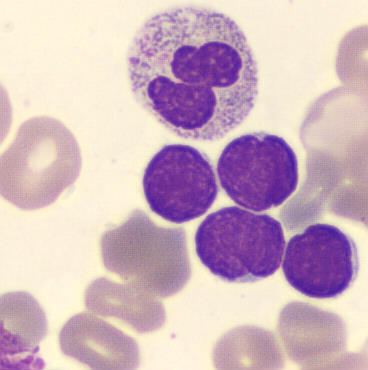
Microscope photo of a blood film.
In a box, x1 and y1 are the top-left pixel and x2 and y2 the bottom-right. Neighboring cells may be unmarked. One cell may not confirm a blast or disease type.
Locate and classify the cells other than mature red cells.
5 cells are marked: follicular lymphoma cell (4) and neutrophil (1).
Neutrophil: x1=106 y1=3 x2=273 y2=131
Follicular lymphoma cell: x1=140 y1=141 x2=219 y2=223
Follicular lymphoma cell: x1=193 y1=205 x2=286 y2=284
Follicular lymphoma cell: x1=215 y1=129 x2=300 y2=210
Follicular lymphoma cell: x1=281 y1=222 x2=361 y2=299